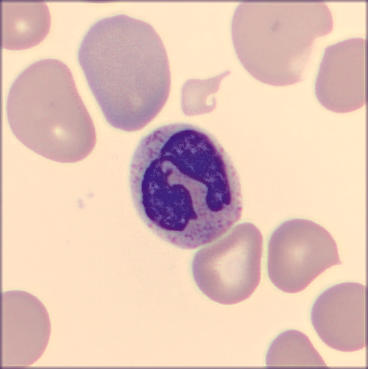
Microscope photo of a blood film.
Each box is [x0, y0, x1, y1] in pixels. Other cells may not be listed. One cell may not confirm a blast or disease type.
Neutrophil: [128, 122, 243, 251]